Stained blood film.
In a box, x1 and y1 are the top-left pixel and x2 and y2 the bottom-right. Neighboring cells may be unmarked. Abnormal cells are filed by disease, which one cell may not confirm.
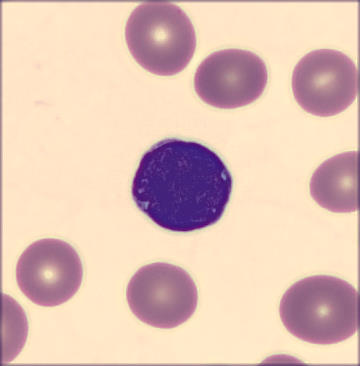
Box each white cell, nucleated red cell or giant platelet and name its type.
Follicular lymphoma cell: x1=130 y1=134 x2=233 y2=234